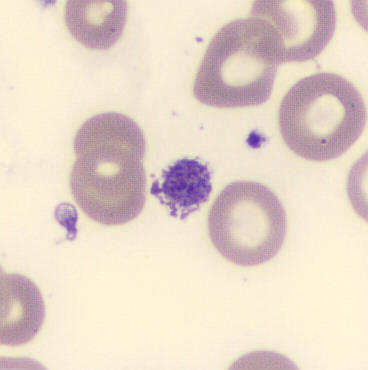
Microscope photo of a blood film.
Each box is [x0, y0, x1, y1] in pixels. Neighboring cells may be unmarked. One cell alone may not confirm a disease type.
Giant platelet: [149, 156, 215, 221]